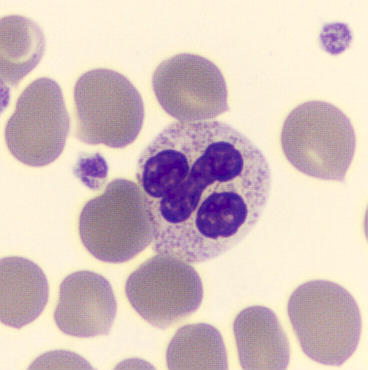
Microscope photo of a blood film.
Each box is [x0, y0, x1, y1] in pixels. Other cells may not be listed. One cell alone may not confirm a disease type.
Neutrophil: [135, 117, 273, 267]